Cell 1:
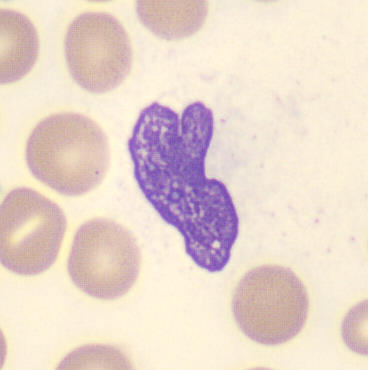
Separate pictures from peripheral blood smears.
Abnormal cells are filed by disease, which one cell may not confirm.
Lysed cell.
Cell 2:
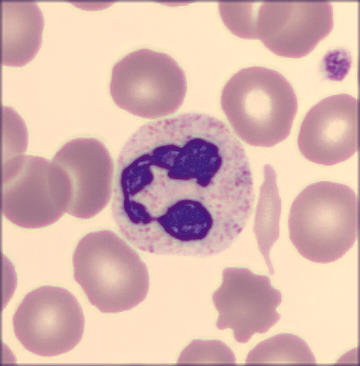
Neutrophil.
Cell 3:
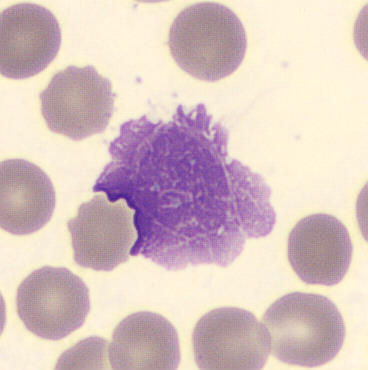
Lysed cell.
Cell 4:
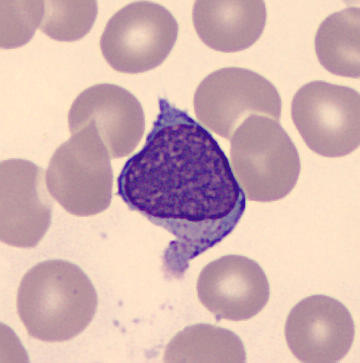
Lymphocyte.
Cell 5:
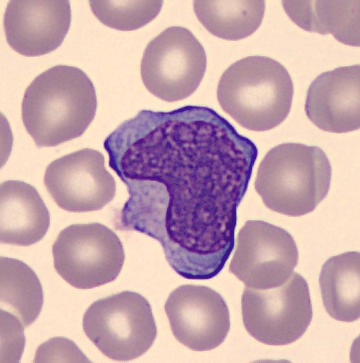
Hyperbasophilic/activated lymphocyte.
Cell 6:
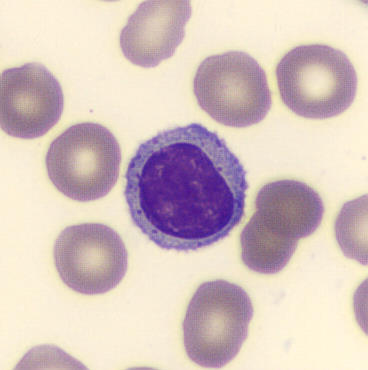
Lymphocyte.
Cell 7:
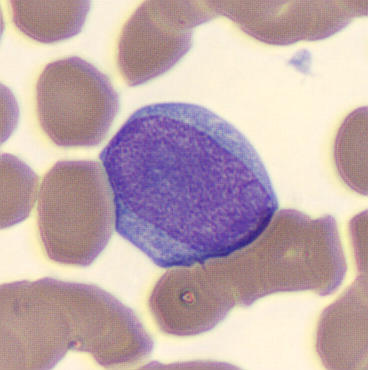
Monoblast.
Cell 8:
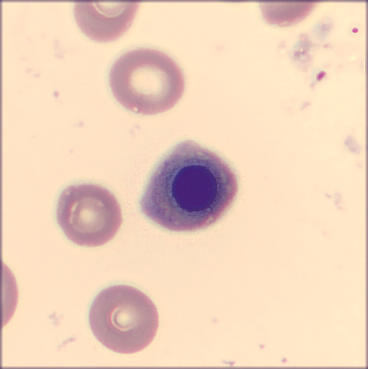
Erythroblast.